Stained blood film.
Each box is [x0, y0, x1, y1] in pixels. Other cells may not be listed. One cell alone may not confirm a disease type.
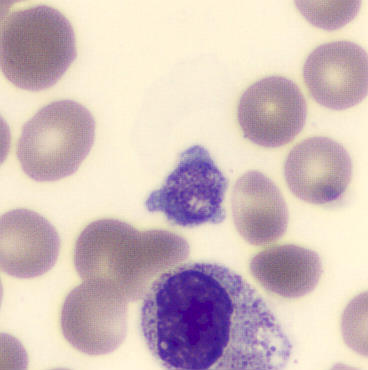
Neutrophil: [132, 260, 289, 370]
Giant platelet: [145, 141, 229, 229]